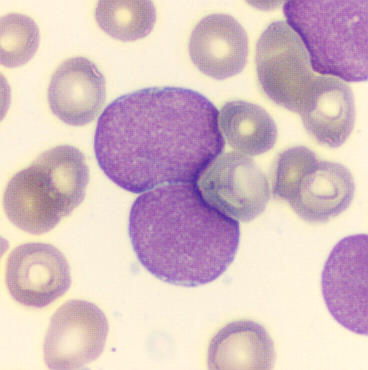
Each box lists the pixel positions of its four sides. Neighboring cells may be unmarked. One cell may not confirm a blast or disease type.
Stained blood film.
Lymphoblast: left=79, top=75, right=222, bottom=176
Lymphoblast: left=127, top=178, right=242, bottom=290